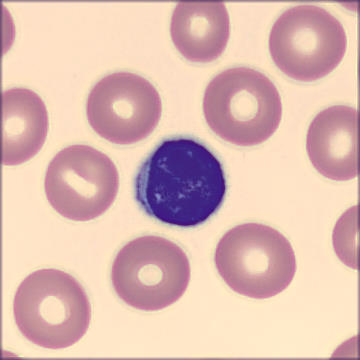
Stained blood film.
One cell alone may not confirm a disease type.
Classified as a chronic lymphocytic leukemia cell.